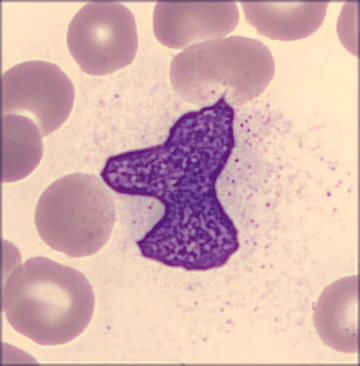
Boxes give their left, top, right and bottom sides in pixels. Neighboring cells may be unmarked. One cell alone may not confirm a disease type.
Stained blood film.
Lysed cell: left=101, top=101, right=249, bottom=273